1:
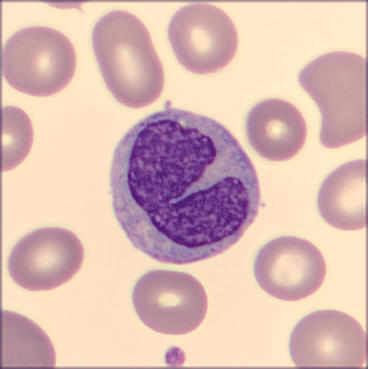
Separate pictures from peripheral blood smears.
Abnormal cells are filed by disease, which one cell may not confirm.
Monocyte.
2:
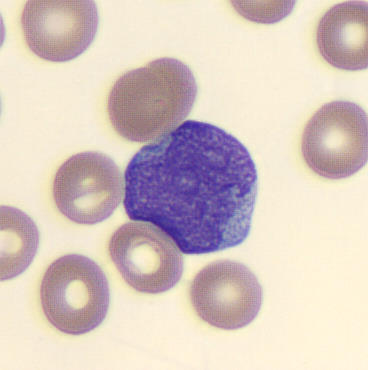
Myeloblast.
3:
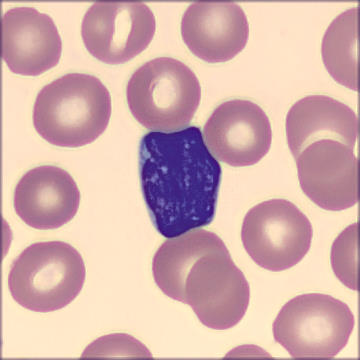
Chronic lymphocytic leukemia cell.
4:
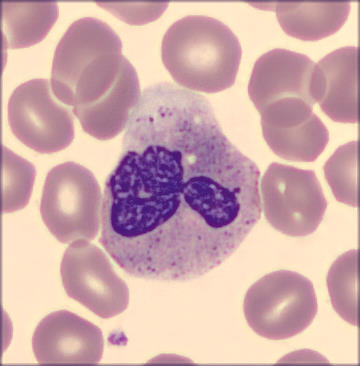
Neutrophil.
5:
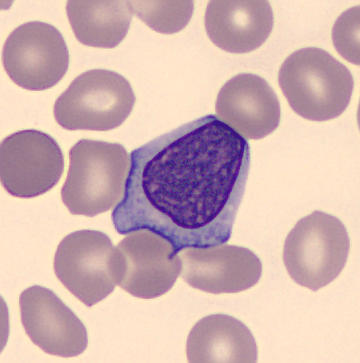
Hyperbasophilic/activated lymphocyte.
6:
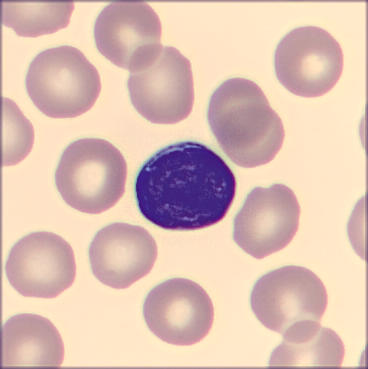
Chronic lymphocytic leukemia cell.
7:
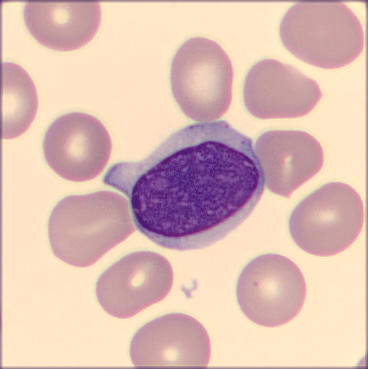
Hyperbasophilic/activated lymphocyte.
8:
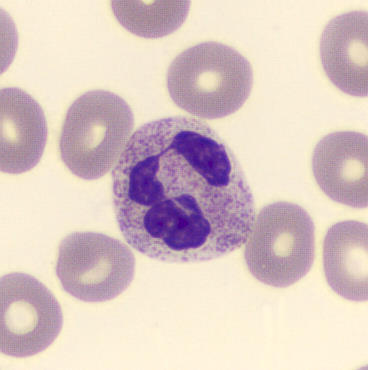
Neutrophil.